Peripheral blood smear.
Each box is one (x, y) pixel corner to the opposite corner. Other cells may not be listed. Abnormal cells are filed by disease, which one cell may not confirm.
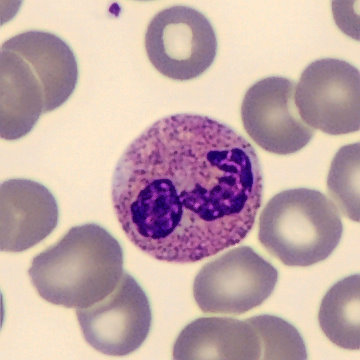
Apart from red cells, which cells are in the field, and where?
Neutrophil: (108, 111) to (267, 265)